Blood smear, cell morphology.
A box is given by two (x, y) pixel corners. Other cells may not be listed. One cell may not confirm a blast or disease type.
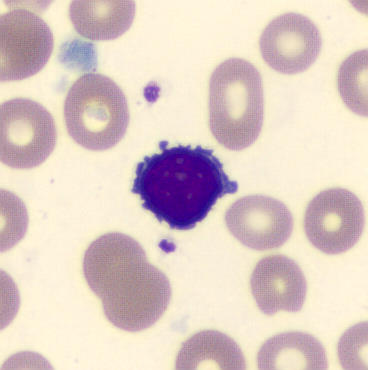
(130, 140)-(236, 230): lymphocyte